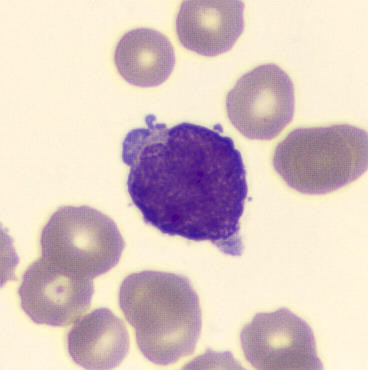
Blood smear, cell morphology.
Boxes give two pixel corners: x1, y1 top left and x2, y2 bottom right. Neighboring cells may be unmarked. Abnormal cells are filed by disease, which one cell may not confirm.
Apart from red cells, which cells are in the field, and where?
Acute promyelocytic leukemia (AML-M3) cell: x1=120 y1=114 x2=252 y2=248